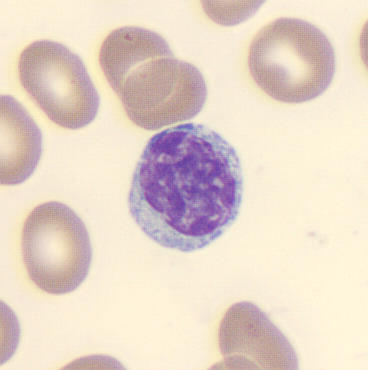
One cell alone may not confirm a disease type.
Microscope photo of a blood film.
Cell type: chronic lymphocytic leukemia cell.